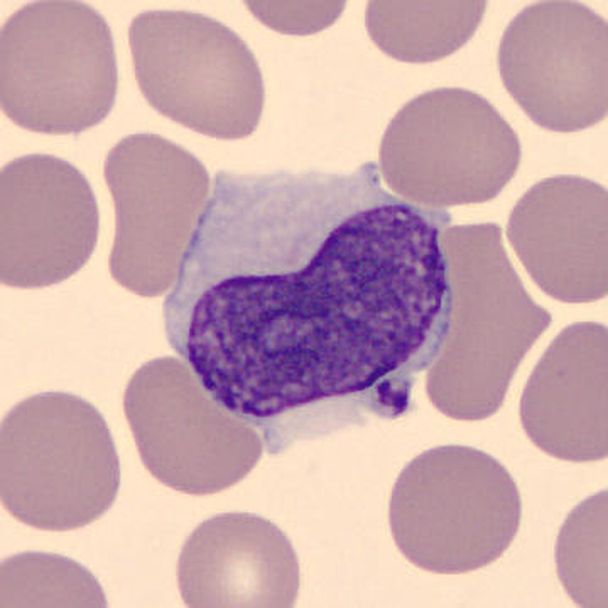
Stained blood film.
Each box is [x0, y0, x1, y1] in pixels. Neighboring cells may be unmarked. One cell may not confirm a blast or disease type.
[164, 162, 457, 450]: lymphocyte